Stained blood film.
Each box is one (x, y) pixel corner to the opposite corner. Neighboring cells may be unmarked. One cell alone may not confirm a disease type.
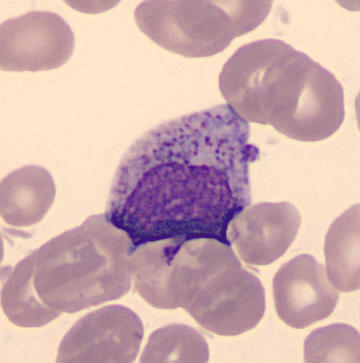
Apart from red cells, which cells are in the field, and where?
Myelocyte: (103, 104) to (254, 276)